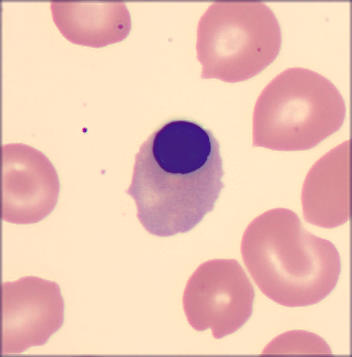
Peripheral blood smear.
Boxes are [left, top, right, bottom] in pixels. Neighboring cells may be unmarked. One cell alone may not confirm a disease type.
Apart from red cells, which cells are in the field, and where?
Erythroblast: [128, 117, 225, 237]